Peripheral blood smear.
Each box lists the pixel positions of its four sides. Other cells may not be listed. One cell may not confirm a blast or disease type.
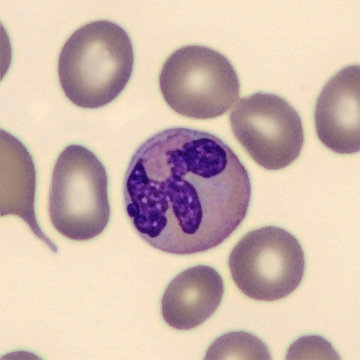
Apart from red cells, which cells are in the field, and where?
Neutrophil: left=120, top=122, right=251, bottom=256